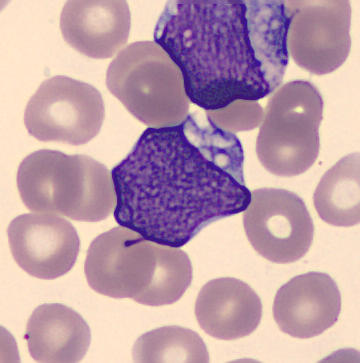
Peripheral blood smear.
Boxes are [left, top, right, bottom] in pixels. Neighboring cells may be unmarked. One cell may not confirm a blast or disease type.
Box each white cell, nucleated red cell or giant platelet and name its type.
Myeloblast: [109, 114, 249, 248]
Myeloblast: [154, 0, 289, 101]